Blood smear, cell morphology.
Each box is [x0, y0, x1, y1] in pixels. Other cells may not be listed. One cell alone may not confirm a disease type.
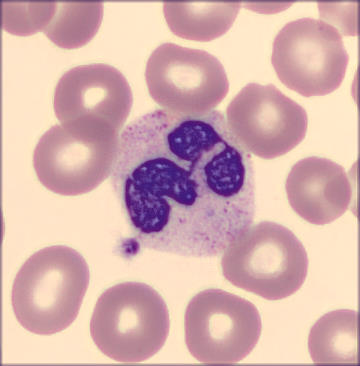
Neutrophil: [112, 105, 256, 259]